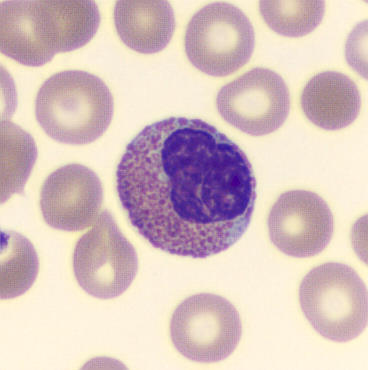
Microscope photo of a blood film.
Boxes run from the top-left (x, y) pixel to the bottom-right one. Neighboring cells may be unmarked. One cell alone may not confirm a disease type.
Eosinophil: (113, 112) to (260, 261)